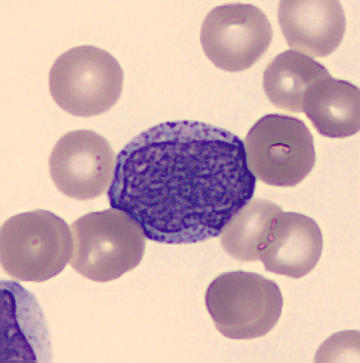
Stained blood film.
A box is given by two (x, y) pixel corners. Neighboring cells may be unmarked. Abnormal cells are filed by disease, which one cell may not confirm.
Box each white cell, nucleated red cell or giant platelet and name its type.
Large granular lymphocyte: (106, 116)-(256, 246)